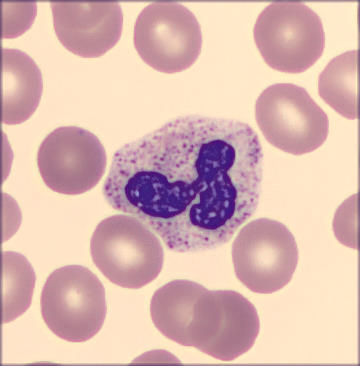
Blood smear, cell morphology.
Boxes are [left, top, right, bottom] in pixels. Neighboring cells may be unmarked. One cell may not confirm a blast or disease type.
[104, 112, 263, 255]: neutrophil